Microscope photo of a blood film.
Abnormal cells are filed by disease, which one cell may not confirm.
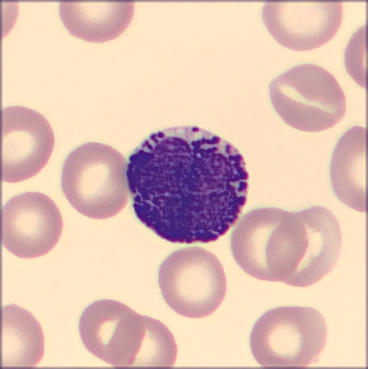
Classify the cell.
Basophil.